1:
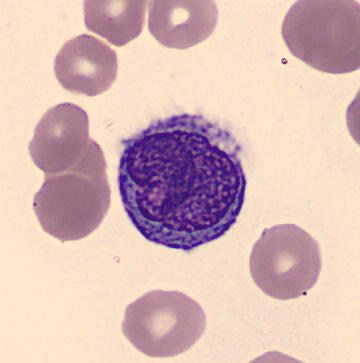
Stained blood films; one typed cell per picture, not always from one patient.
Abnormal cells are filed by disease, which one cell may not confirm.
Monoblast.
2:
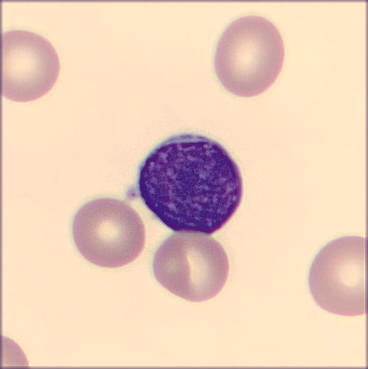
Lymphoblast.
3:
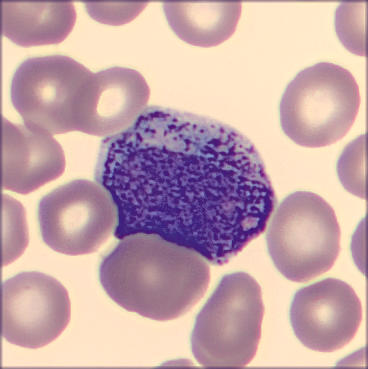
Myelocyte.
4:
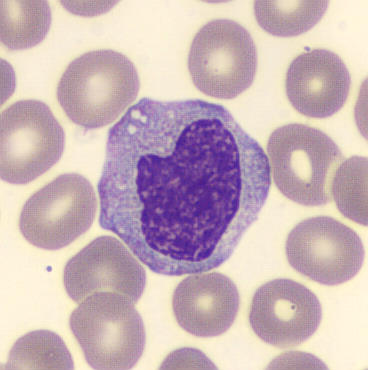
Monocyte.